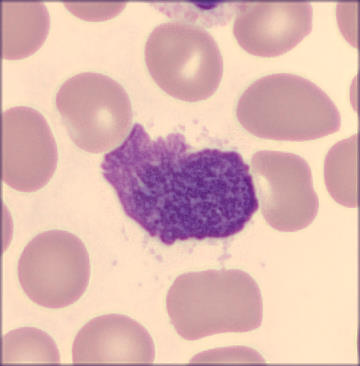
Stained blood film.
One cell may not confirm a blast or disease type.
The cell is a lysed cell.